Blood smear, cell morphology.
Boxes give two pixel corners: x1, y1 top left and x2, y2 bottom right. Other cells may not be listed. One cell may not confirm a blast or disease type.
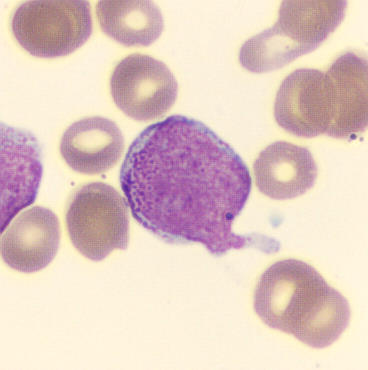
Acute promyelocytic leukemia (AML-M3) cell: x1=120 y1=110 x2=254 y2=251